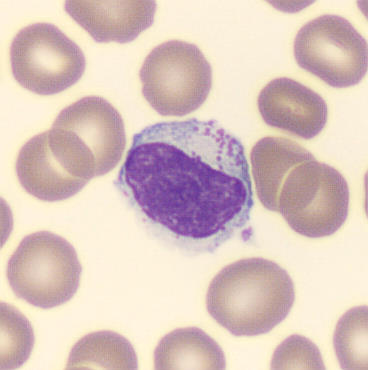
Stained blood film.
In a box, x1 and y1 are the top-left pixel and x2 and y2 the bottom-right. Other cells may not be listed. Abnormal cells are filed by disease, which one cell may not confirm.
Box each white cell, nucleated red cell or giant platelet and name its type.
Large granular lymphocyte: x1=115 y1=114 x2=257 y2=259